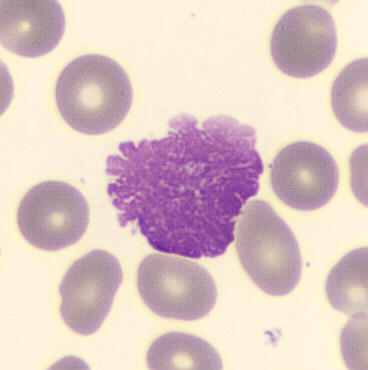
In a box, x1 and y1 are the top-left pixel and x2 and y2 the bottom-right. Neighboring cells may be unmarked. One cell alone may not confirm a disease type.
Stained blood film.
Lysed cell: x1=104 y1=113 x2=265 y2=261